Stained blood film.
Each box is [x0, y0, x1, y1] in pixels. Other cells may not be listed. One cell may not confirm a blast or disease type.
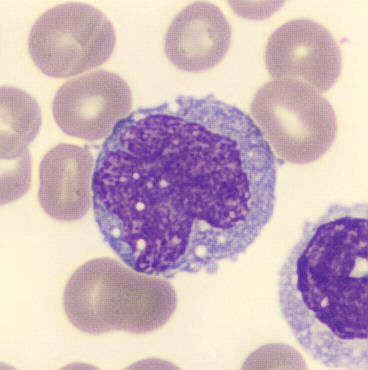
Monocyte: [87, 88, 276, 281]